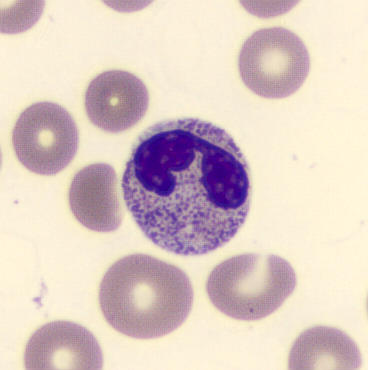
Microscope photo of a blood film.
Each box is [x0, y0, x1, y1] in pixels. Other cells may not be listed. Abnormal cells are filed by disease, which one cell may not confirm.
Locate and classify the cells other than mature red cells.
Neutrophil: [121, 114, 255, 259]